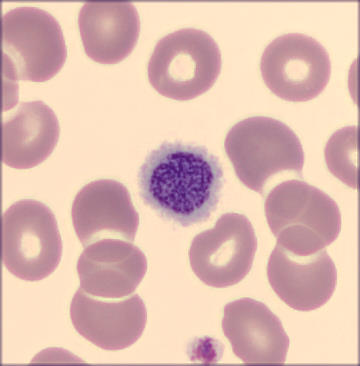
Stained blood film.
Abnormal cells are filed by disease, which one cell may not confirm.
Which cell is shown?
Giant platelet.